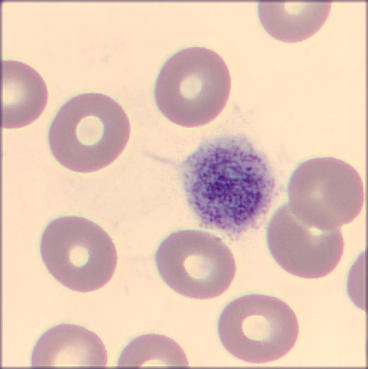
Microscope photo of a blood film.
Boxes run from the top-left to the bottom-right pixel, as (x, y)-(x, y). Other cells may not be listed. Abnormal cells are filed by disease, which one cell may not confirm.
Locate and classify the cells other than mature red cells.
Giant platelet: (180, 134)-(275, 237)